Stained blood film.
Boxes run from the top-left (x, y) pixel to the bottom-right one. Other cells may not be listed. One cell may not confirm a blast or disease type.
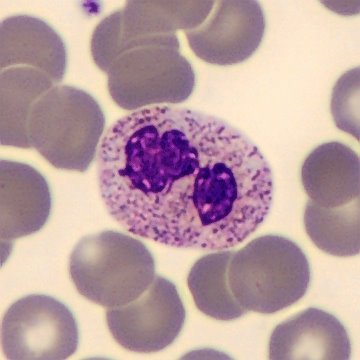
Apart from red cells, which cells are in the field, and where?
Neutrophil: (95, 100) to (276, 253)